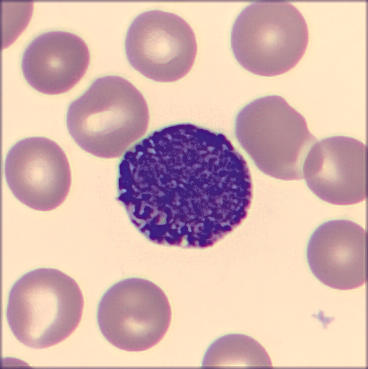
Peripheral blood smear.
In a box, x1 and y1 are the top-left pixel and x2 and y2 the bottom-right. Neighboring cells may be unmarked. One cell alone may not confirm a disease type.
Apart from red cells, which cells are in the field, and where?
Basophil: x1=113 y1=121 x2=253 y2=250